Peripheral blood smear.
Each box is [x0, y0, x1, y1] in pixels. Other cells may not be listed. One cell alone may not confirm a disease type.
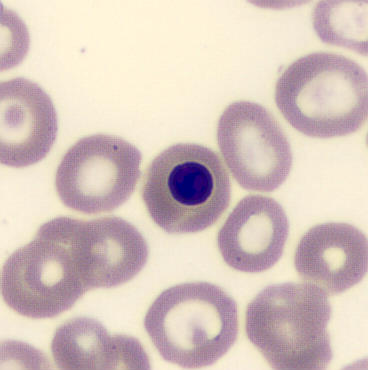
Erythroblast: [144, 140, 231, 235]